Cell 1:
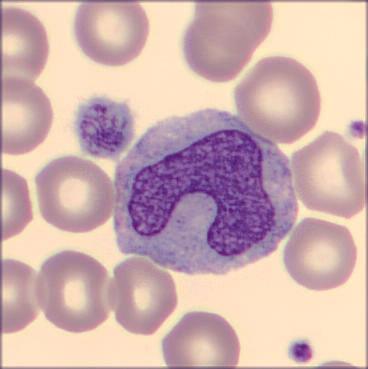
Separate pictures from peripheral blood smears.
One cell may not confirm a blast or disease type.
Monocyte.
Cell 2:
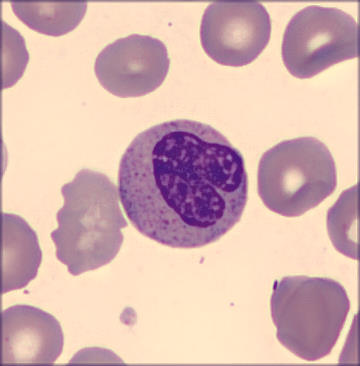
Neutrophil.
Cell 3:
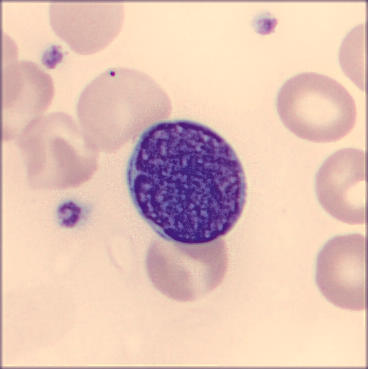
Sézary cell.